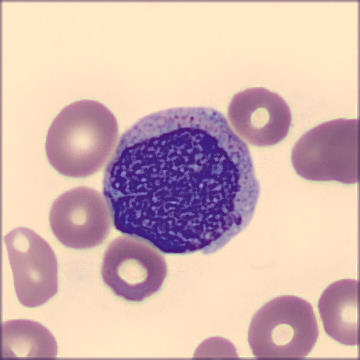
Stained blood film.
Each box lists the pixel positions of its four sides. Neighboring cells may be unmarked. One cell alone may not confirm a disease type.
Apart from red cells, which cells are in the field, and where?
Acute promyelocytic leukemia (AML-M3) cell: left=101, top=105, right=261, bottom=256